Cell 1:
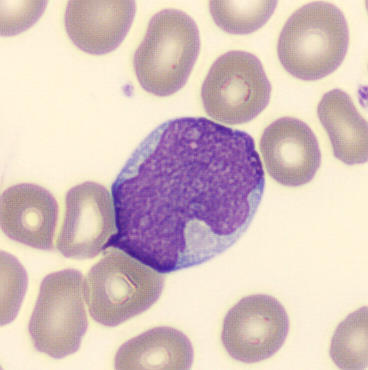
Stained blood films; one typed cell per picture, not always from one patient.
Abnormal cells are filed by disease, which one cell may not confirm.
Myeloblast.
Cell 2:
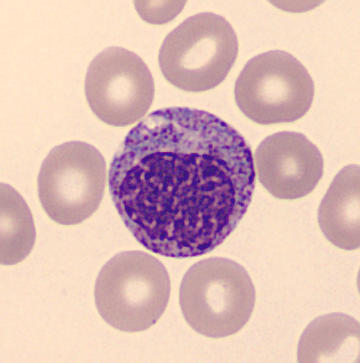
Myelocyte.